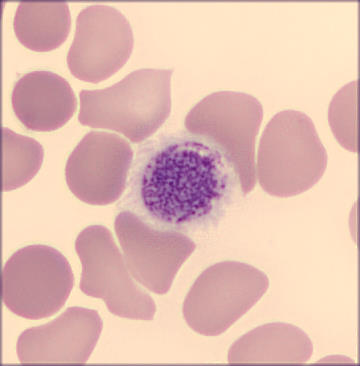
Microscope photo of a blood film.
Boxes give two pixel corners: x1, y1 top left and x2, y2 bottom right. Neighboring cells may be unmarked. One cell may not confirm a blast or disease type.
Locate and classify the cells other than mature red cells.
Giant platelet: x1=138 y1=131 x2=230 y2=228